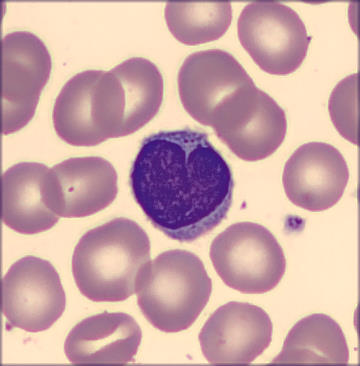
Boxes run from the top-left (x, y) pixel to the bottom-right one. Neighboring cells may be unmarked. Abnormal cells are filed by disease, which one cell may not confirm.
Microscope photo of a blood film.
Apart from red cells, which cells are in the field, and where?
Large granular lymphocyte: (128, 125) to (234, 242)